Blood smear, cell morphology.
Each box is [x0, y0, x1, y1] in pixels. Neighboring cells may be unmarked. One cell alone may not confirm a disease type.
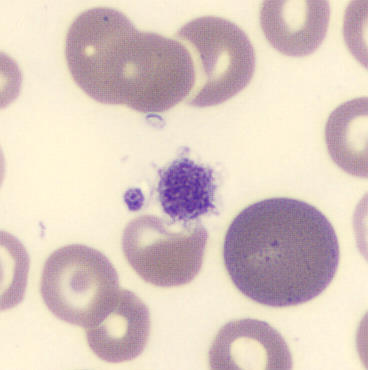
Giant platelet: [154, 158, 221, 221]